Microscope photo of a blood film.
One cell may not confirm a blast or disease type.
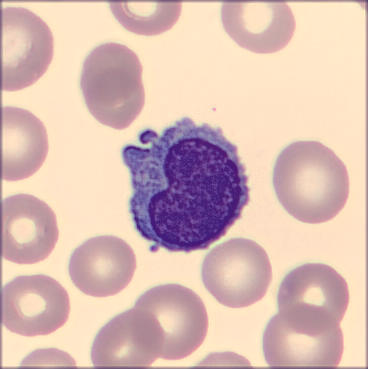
Classified as a lymphoblast.